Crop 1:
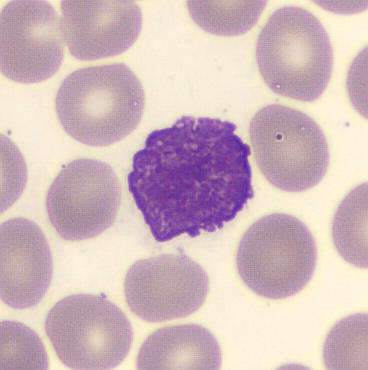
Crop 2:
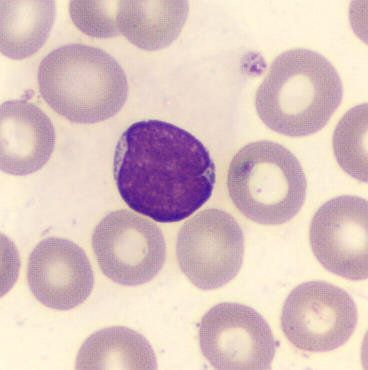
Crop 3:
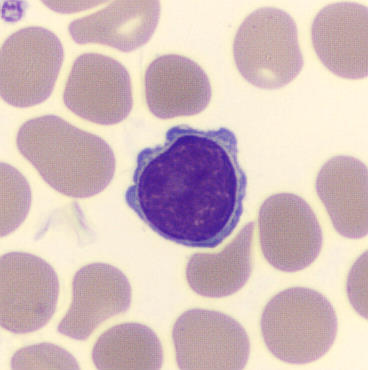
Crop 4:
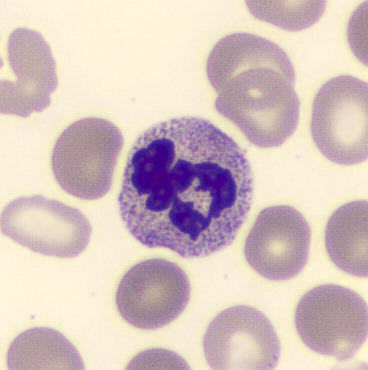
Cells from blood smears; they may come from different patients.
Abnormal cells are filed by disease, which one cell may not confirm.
Crop 1: lysed cell
Crop 2: mantle cell lymphoma cell
Crop 3: lymphocyte
Crop 4: neutrophil